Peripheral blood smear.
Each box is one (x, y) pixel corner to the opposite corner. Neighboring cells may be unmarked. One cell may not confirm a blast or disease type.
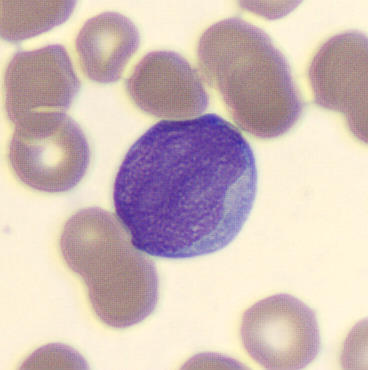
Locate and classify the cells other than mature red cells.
Undifferentiated blast: (108, 108) to (265, 264)